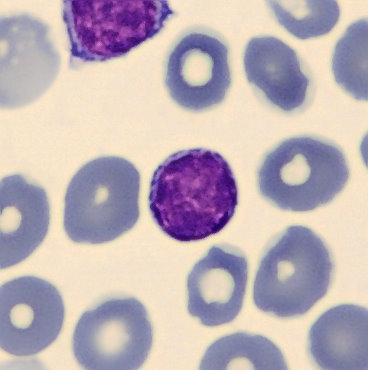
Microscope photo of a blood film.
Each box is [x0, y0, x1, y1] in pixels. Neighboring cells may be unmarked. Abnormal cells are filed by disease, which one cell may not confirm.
Chronic lymphocytic leukemia cell: [58, 0, 175, 65]
Chronic lymphocytic leukemia cell: [146, 144, 241, 242]